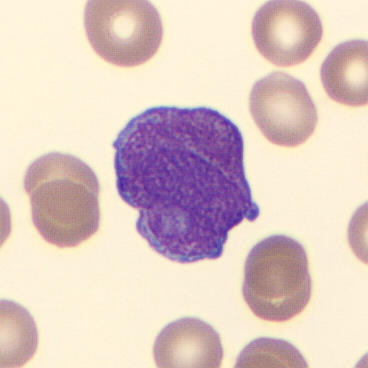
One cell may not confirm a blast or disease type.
Microscope photo of a blood film.
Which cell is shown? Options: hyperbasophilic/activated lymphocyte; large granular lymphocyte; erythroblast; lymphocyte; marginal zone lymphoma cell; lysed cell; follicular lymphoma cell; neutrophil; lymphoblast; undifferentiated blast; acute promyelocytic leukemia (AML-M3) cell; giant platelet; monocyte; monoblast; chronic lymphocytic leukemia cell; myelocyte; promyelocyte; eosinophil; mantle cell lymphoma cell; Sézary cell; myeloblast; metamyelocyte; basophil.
Acute promyelocytic leukemia (AML-M3) cell.